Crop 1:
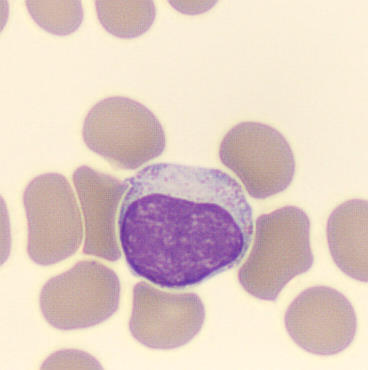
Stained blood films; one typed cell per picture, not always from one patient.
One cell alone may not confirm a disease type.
Large granular lymphocyte.
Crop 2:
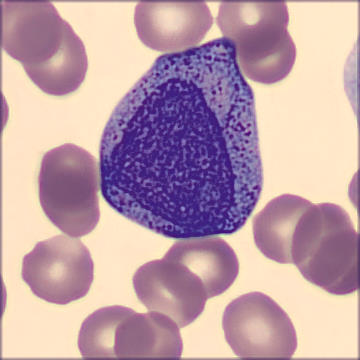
Acute promyelocytic leukemia (AML-M3) cell.
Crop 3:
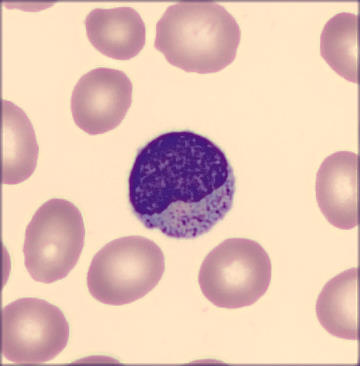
Large granular lymphocyte.
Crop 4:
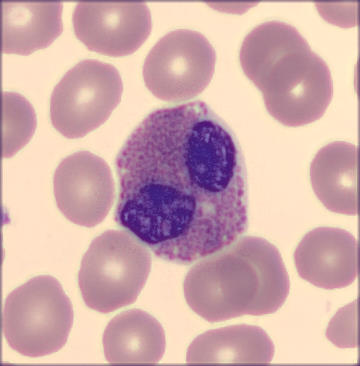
Eosinophil.